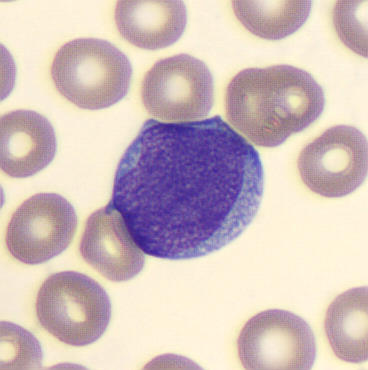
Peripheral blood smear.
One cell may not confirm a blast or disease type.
Cell type: myeloblast.